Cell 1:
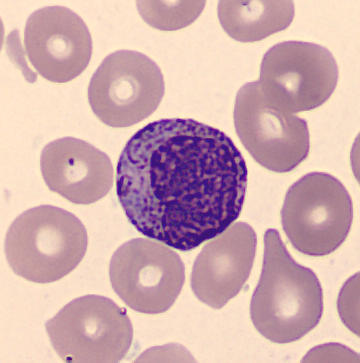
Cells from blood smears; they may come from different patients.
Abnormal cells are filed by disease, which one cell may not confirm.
Myelocyte.
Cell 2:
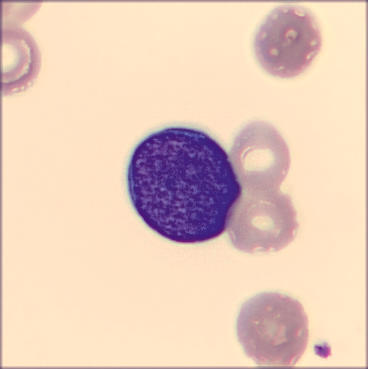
Lymphoblast.
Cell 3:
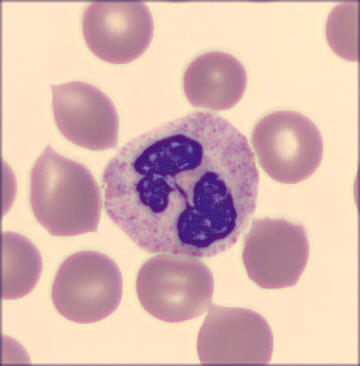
Neutrophil.